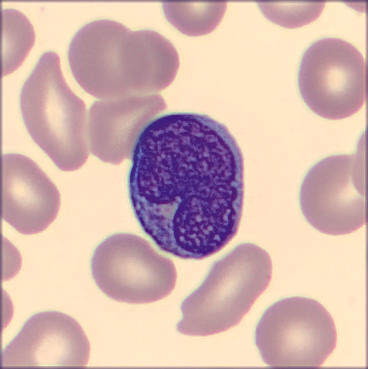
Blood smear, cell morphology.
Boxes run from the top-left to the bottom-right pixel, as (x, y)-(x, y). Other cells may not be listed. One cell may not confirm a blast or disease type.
Myeloblast: (125, 110)-(246, 260)